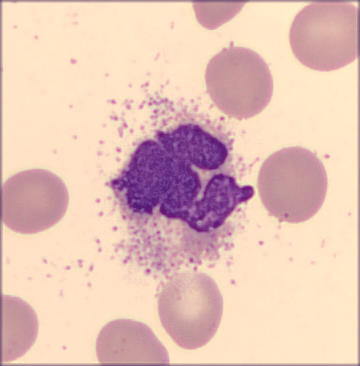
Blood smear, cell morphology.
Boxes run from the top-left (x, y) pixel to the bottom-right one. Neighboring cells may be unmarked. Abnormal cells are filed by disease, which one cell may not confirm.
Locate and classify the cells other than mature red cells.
Lysed cell: (110, 107) to (253, 286)